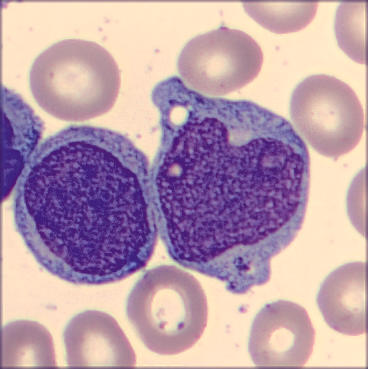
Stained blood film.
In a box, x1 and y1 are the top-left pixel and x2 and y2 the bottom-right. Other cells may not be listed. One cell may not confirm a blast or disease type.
x1=11 y1=124 x2=161 y2=287: monoblast
x1=148 y1=75 x2=310 y2=294: monoblast